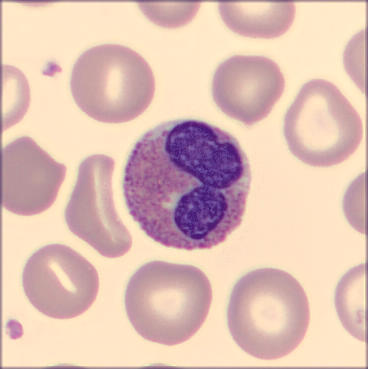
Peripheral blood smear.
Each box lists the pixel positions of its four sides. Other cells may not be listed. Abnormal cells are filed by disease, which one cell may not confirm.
Eosinophil: left=120, top=117, right=251, bottom=251